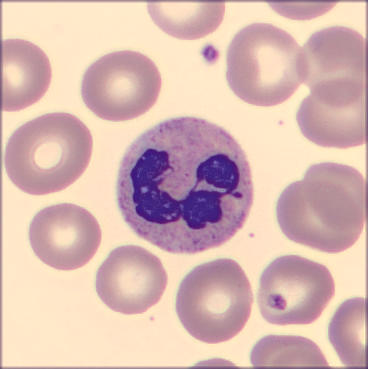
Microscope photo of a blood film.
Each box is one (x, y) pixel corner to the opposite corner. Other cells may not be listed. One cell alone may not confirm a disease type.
(114, 115) to (255, 257): neutrophil